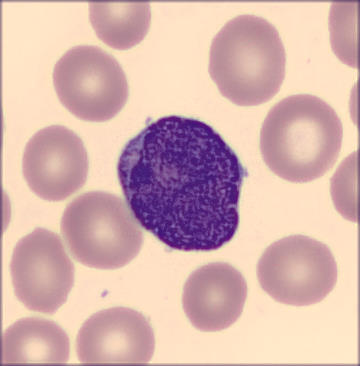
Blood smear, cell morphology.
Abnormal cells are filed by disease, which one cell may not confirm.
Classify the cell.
Acute promyelocytic leukemia (AML-M3) cell.